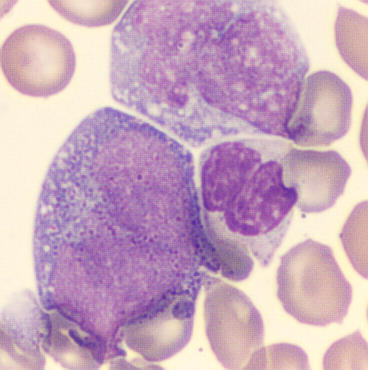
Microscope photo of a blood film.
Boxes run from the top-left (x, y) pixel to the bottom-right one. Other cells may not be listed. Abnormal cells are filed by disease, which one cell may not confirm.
3 cells are marked: monoblast (2) and neutrophil (1).
Monoblast: (26, 107) to (208, 361)
Monoblast: (97, 0) to (310, 145)
Neutrophil: (208, 147) to (295, 253)